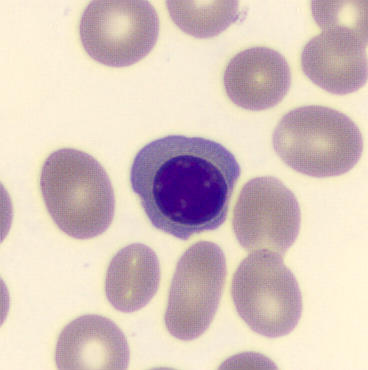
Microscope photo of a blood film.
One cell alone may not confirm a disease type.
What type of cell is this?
This is an erythroblast.